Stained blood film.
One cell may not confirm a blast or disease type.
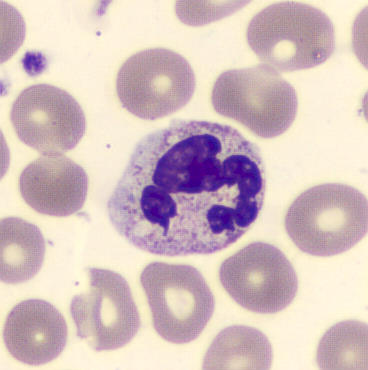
Cell type: neutrophil.